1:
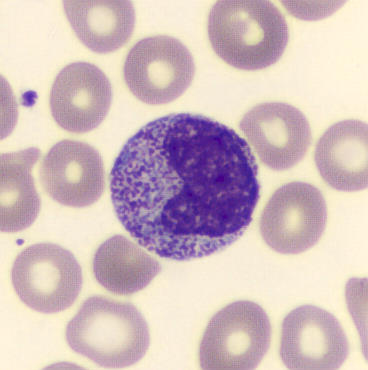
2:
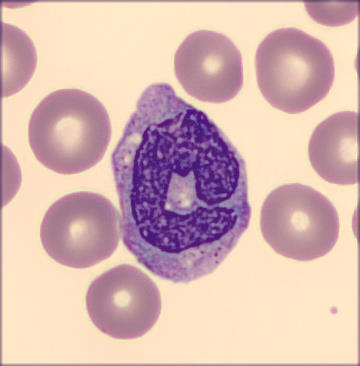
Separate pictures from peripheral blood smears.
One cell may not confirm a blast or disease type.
1: metamyelocyte
2: monocyte